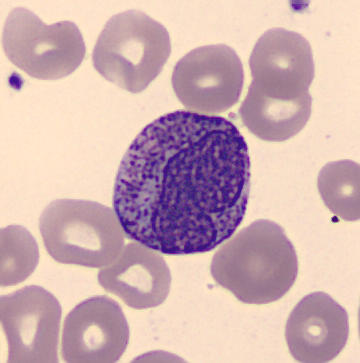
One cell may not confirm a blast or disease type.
Blood smear, cell morphology.
Metamyelocyte.